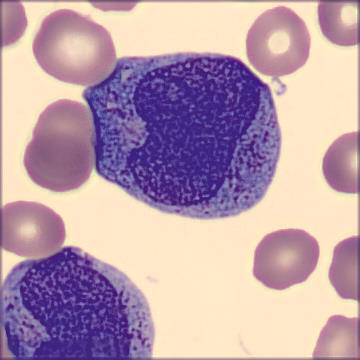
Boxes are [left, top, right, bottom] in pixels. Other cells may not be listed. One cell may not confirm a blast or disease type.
Stained blood film.
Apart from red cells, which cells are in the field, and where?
Acute promyelocytic leukemia (AML-M3) cell: [11, 237, 191, 360]
Acute promyelocytic leukemia (AML-M3) cell: [84, 48, 284, 221]